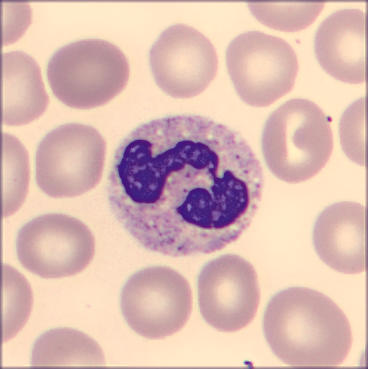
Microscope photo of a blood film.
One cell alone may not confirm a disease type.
Classified as a neutrophil.